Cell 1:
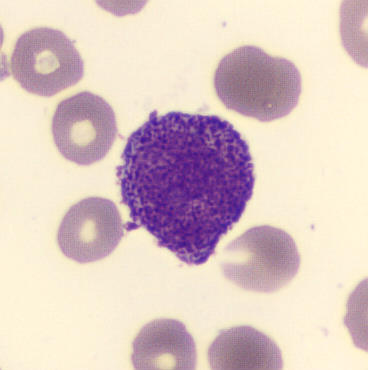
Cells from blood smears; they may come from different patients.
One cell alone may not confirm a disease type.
Acute promyelocytic leukemia (AML-M3) cell.
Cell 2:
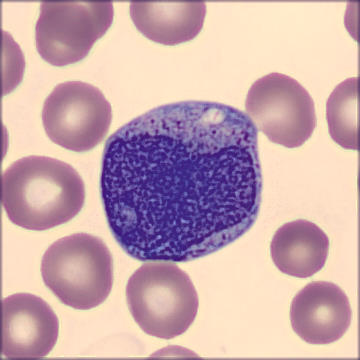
Acute promyelocytic leukemia (AML-M3) cell.
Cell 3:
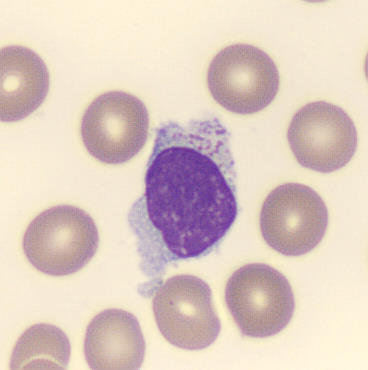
Large granular lymphocyte.
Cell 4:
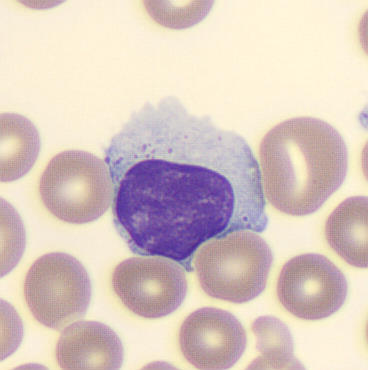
Large granular lymphocyte.